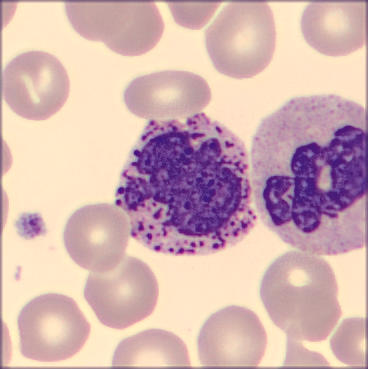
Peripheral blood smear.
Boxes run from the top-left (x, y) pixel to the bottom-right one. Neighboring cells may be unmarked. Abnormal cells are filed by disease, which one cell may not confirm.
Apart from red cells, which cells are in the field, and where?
Basophil: (113, 112) to (256, 260)
Neutrophil: (246, 94) to (367, 255)